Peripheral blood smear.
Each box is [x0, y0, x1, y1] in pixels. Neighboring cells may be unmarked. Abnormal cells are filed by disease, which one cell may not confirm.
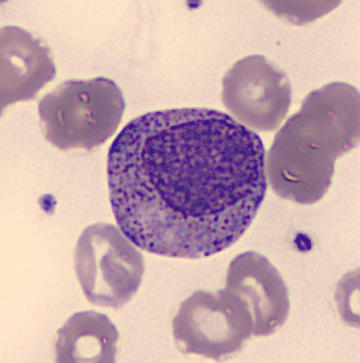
[103, 104, 269, 259]: myelocyte